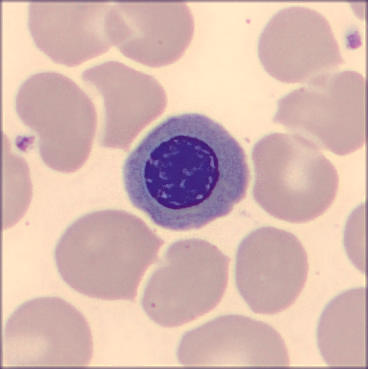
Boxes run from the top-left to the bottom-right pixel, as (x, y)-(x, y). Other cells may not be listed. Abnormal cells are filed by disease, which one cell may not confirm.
Stained blood film.
(123, 111)-(249, 232): erythroblast